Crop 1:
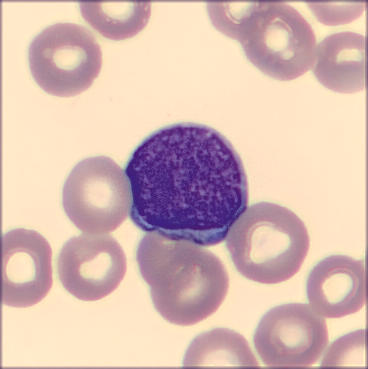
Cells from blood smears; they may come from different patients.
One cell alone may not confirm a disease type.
Undifferentiated blast.
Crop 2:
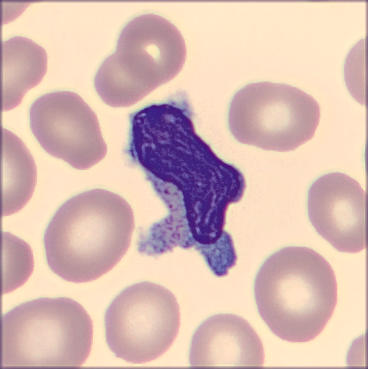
Large granular lymphocyte.